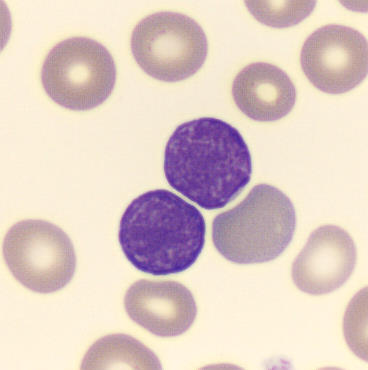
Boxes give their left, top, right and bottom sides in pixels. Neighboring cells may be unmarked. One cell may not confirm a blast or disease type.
Stained blood film.
left=115, top=186, right=208, bottom=276: follicular lymphoma cell
left=161, top=114, right=254, bottom=208: follicular lymphoma cell